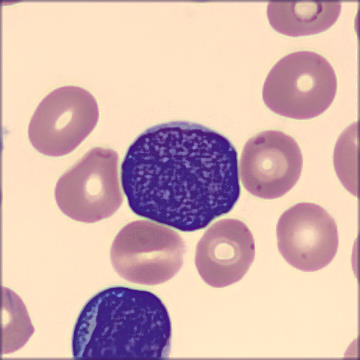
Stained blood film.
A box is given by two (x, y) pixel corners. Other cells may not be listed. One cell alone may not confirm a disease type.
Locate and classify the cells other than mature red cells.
Lymphoblast: (71, 282)-(172, 359)
Lymphoblast: (121, 118)-(240, 233)